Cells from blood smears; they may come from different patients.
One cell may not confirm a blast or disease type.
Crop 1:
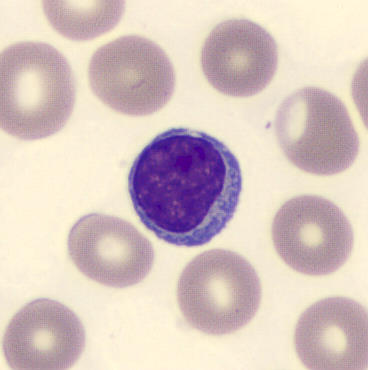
Lymphocyte.
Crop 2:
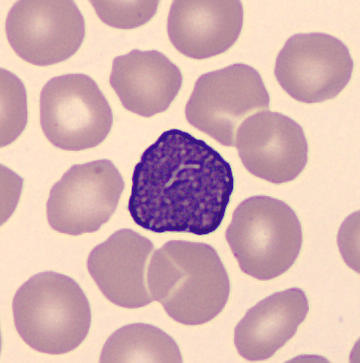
Follicular lymphoma cell.
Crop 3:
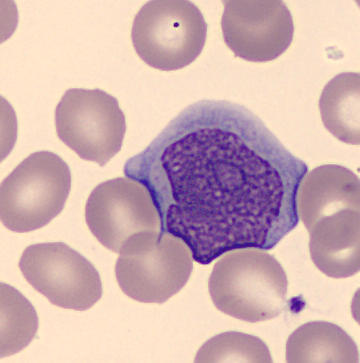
Mantle cell lymphoma cell.
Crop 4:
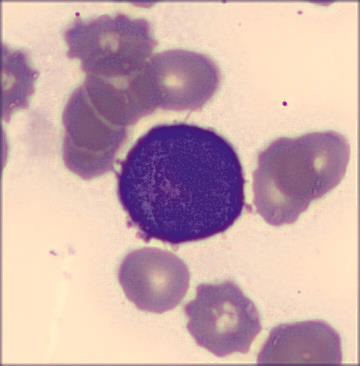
Acute promyelocytic leukemia (AML-M3) cell.